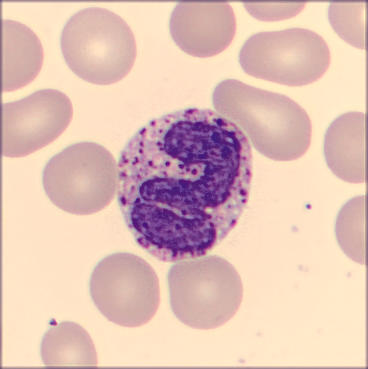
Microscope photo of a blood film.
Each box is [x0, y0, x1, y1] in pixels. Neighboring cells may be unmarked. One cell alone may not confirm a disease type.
[115, 104, 254, 263]: basophil